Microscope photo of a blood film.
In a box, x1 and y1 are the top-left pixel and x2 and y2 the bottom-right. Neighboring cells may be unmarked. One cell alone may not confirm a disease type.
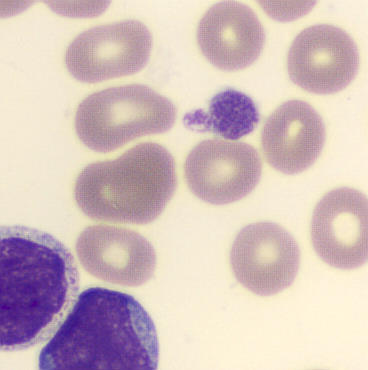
Giant platelet: x1=180 y1=57 x2=257 y2=188